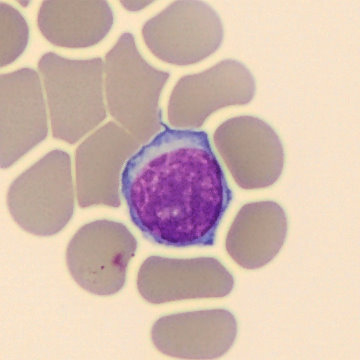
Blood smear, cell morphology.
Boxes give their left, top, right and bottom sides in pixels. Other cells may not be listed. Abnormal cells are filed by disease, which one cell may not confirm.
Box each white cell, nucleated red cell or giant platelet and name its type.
Lymphocyte: left=117, top=122, right=233, bottom=253